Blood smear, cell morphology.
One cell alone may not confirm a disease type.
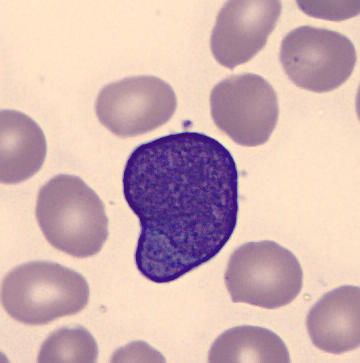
Cell type: myeloblast.